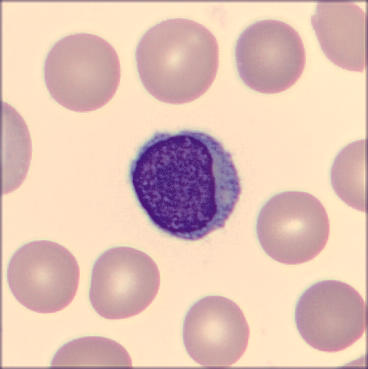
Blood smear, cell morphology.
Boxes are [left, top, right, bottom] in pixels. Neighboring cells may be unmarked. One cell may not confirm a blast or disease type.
Lymphocyte: [129, 126, 242, 240]